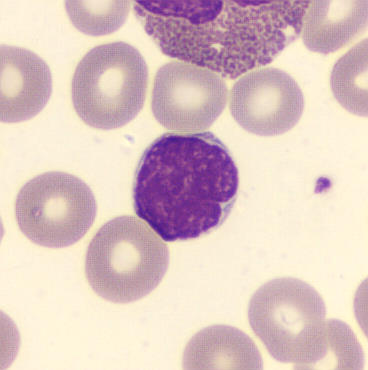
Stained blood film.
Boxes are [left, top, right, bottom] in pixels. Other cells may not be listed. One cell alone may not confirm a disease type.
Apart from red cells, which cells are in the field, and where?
Mantle cell lymphoma cell: [131, 129, 241, 242]